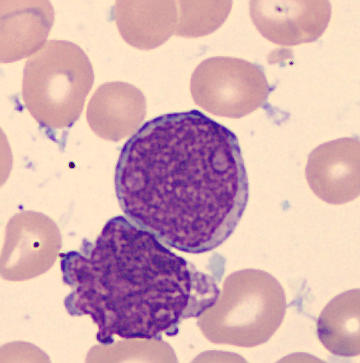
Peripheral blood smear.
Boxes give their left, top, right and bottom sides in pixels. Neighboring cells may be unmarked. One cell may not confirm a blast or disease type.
left=58, top=213, right=219, bottom=343: lymphoblast
left=112, top=106, right=250, bottom=253: lymphoblast